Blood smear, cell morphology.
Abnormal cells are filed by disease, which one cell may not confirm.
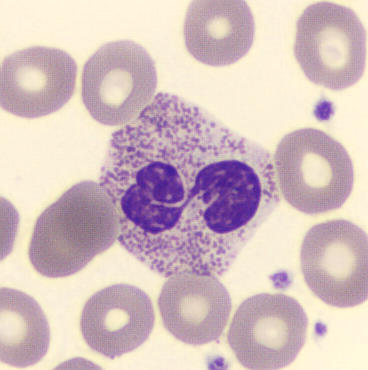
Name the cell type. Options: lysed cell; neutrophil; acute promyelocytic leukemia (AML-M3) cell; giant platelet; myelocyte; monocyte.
Neutrophil.